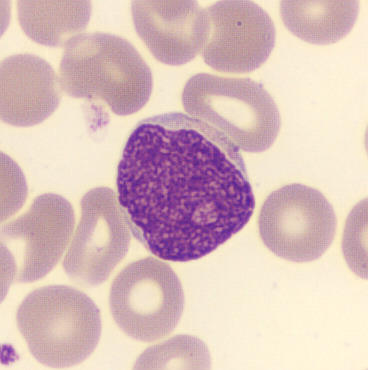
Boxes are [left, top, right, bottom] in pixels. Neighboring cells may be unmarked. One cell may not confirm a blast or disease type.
Microscope photo of a blood film.
[114, 111, 256, 263]: myeloblast